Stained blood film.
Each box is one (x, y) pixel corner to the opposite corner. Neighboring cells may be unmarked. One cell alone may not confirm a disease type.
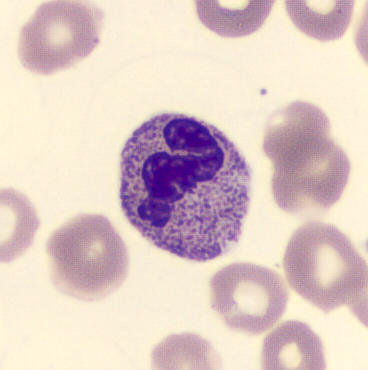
(115, 109) to (255, 264): neutrophil